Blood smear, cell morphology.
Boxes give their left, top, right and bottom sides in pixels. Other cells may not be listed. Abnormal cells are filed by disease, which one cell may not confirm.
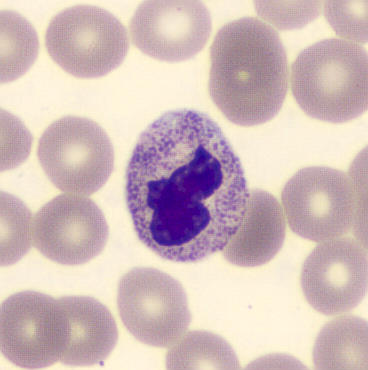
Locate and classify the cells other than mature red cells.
Neutrophil: left=122, top=107, right=251, bottom=264